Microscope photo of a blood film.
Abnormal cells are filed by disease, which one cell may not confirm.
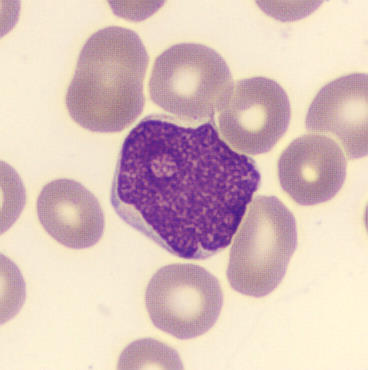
This is a myeloblast or monoblast (labeled differently on repeated readings).